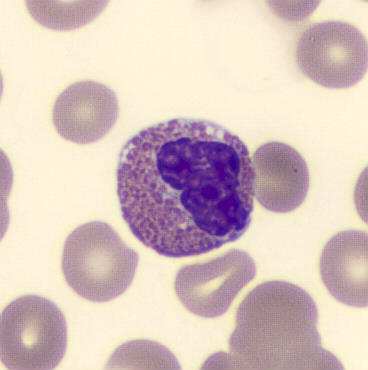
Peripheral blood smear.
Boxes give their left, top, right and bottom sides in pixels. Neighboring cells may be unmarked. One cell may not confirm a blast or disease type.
left=113, top=114, right=258, bottom=261: eosinophil